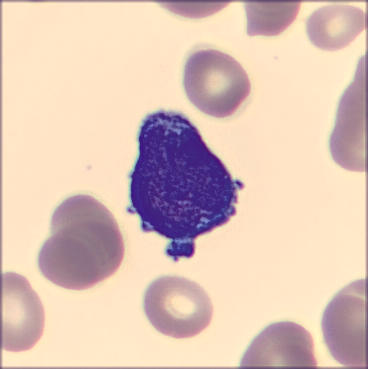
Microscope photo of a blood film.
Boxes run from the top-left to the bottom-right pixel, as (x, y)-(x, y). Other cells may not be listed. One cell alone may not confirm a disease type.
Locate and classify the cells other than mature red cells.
Acute promyelocytic leukemia (AML-M3) cell: (126, 107)-(239, 245)